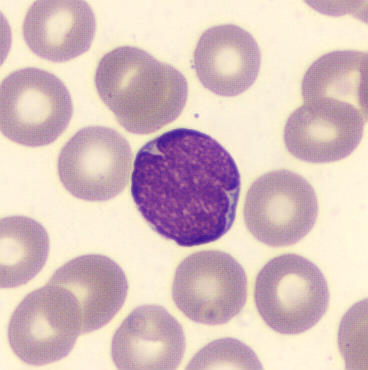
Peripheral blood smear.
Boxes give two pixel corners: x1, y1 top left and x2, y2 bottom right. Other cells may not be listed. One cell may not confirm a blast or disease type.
x1=128 y1=125 x2=243 y2=249: mantle cell lymphoma cell